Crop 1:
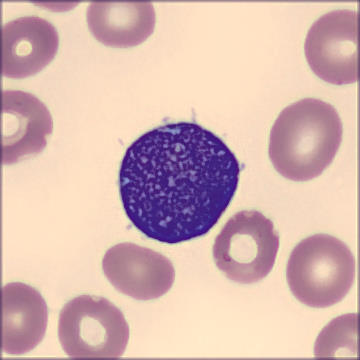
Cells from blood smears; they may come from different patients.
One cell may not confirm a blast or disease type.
Undifferentiated blast.
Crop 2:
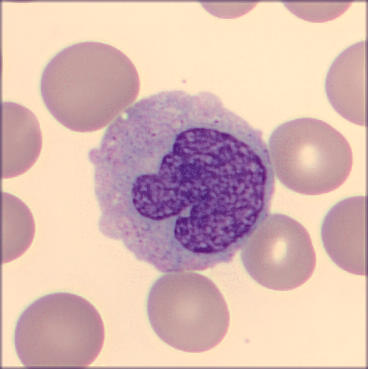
Monocyte.
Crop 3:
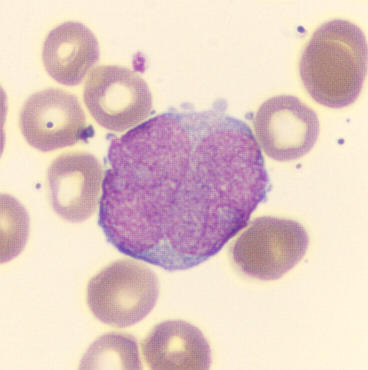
Acute promyelocytic leukemia (AML-M3) cell.
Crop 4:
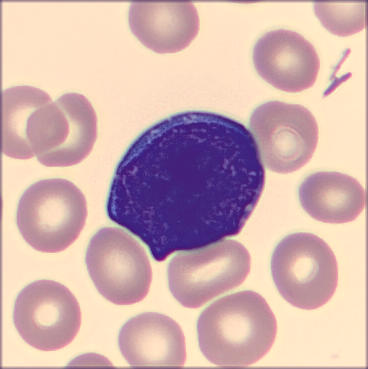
Lymphoblast.